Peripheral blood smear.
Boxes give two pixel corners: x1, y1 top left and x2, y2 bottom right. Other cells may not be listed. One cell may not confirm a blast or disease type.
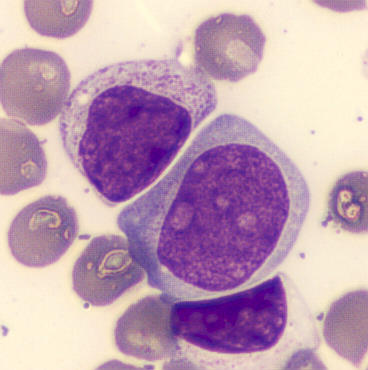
Monoblast: x1=119 y1=104 x2=310 y2=295